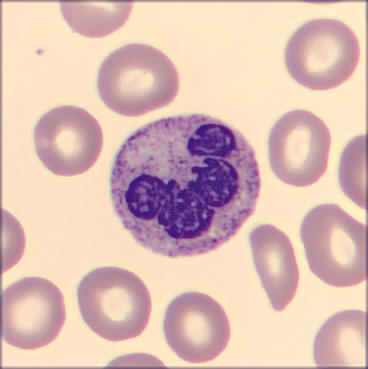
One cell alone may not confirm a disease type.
Peripheral blood smear.
Classified as a neutrophil.